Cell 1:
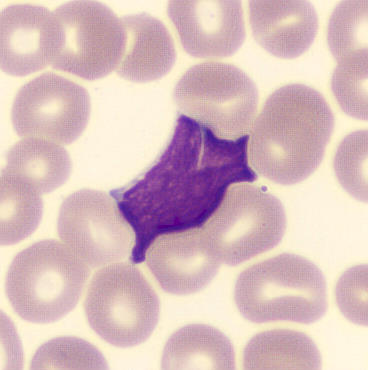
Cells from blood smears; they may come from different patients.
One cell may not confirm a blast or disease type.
Follicular lymphoma cell.
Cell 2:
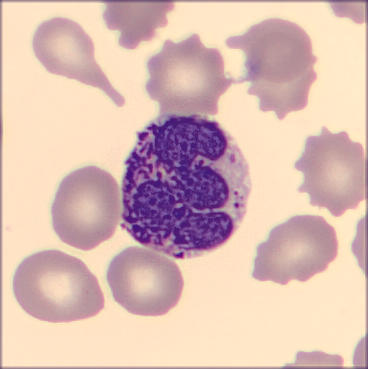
Basophil.
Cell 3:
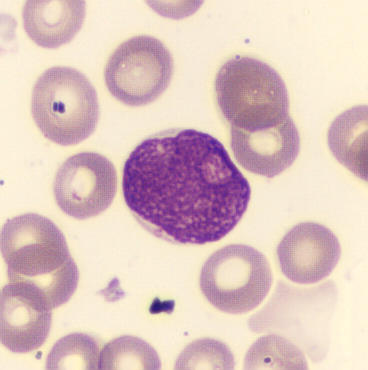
Lymphoblast.
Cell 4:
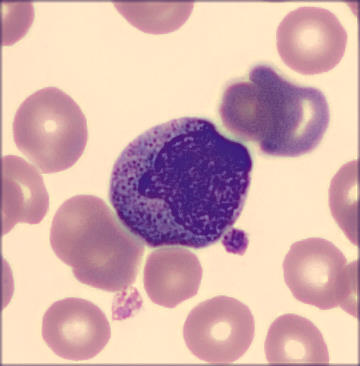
Myelocyte.
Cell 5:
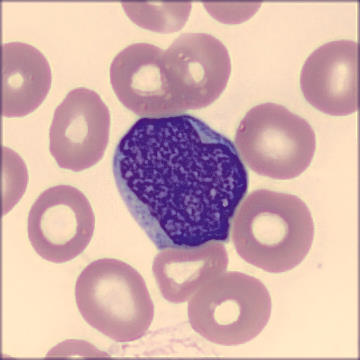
Undifferentiated blast.
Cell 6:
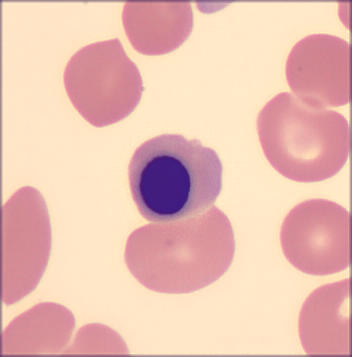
Erythroblast.